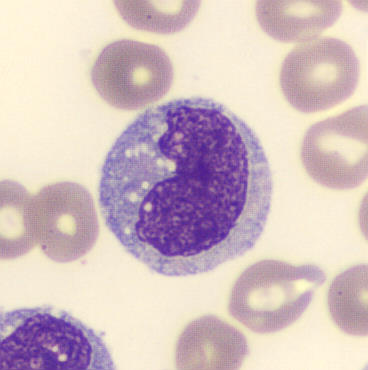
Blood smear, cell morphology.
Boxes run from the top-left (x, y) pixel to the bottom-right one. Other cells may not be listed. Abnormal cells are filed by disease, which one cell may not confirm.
Monocyte: (93, 92) to (276, 280)